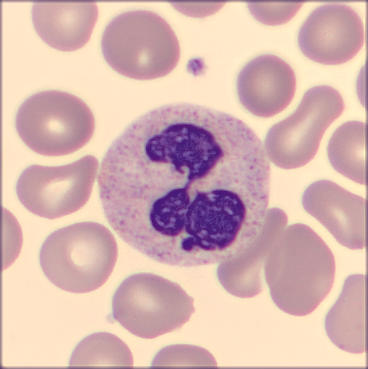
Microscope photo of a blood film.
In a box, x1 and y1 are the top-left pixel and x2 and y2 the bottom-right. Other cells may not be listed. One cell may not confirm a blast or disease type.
x1=97 y1=101 x2=273 y2=270: neutrophil